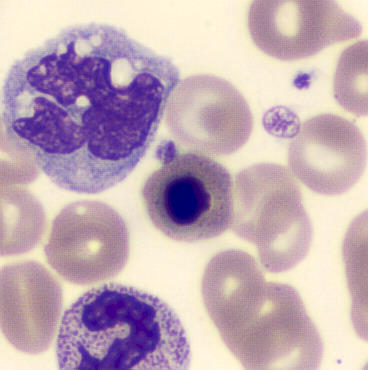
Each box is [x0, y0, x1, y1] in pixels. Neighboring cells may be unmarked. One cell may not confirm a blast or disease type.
Blood smear, cell morphology.
[9, 41, 147, 205]: monocyte
[142, 150, 235, 243]: erythroblast